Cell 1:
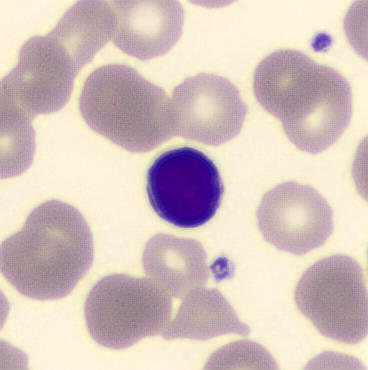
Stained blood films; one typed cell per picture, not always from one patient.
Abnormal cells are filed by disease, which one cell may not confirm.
Chronic lymphocytic leukemia cell.
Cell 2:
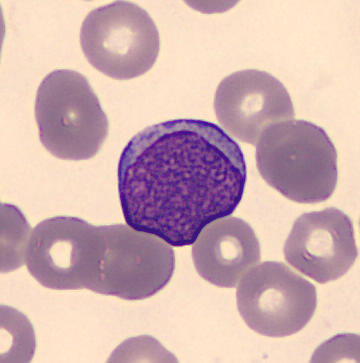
Undifferentiated blast.